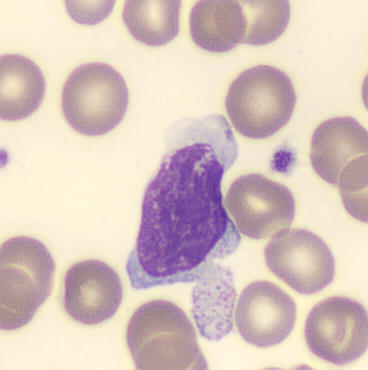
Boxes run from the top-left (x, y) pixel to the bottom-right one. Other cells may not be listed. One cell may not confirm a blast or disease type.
Peripheral blood smear.
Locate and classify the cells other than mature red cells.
Large granular lymphocyte: (122, 116) to (243, 292)